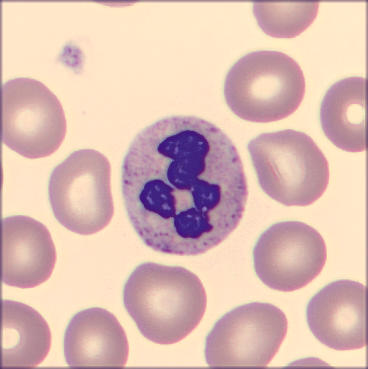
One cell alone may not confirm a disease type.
Microscope photo of a blood film.
Classified as a neutrophil.